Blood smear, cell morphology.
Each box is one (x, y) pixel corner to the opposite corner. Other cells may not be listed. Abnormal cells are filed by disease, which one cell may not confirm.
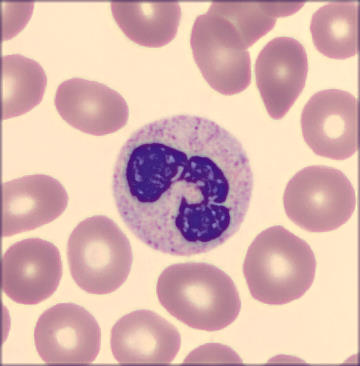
Neutrophil: (111, 113) to (255, 259)